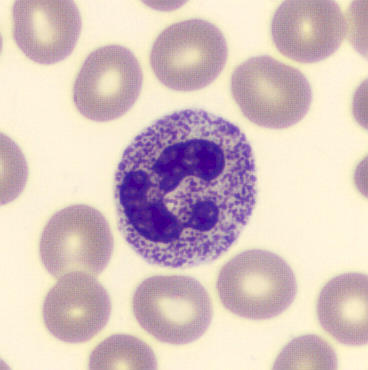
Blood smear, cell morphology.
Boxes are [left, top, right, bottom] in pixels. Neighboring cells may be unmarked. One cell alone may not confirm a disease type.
Neutrophil: [112, 106, 261, 270]